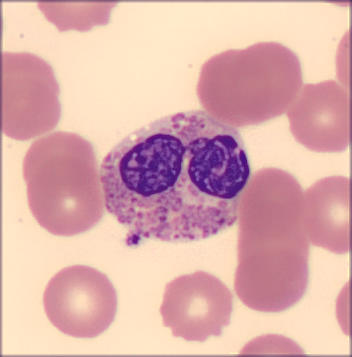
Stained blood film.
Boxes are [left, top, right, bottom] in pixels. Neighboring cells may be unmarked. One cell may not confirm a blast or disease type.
Eosinophil: [99, 108, 252, 245]